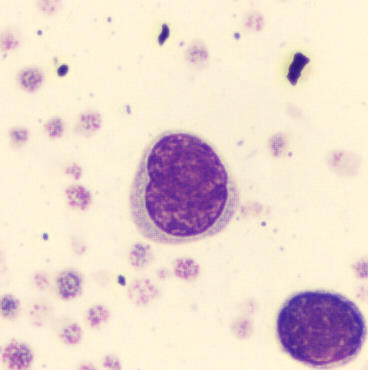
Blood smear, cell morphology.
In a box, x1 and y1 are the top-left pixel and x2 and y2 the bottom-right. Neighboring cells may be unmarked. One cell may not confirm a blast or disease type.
Sézary cell: x1=128 y1=128 x2=240 y2=246